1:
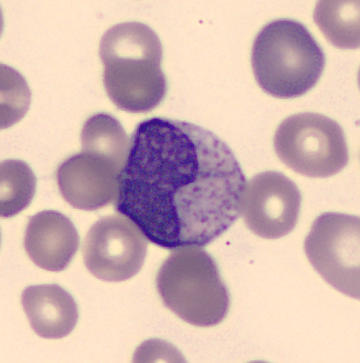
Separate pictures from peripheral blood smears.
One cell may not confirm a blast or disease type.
Metamyelocyte.
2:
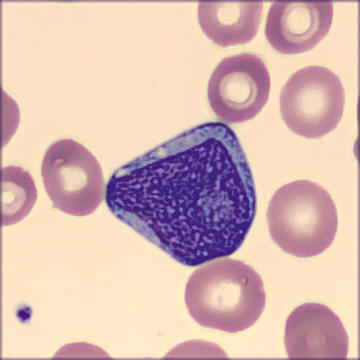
Undifferentiated blast.
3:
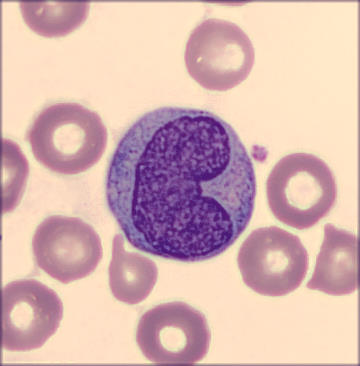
Monocyte.
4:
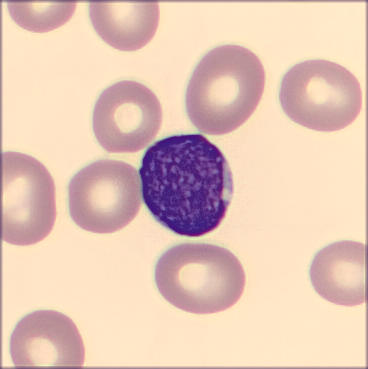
Lymphoblast.